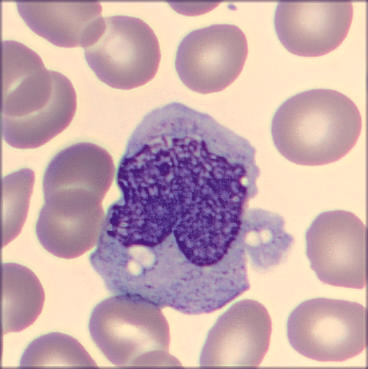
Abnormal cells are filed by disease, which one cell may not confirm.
Peripheral blood smear.
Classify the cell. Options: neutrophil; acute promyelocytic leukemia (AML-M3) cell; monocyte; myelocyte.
Monocyte.